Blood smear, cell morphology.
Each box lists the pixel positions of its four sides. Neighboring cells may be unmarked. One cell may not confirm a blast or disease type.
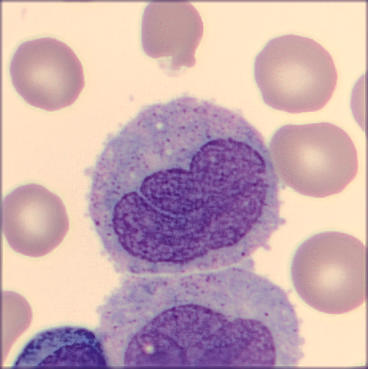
left=85, top=95, right=278, bottom=280: monocyte
left=122, top=292, right=308, bottom=369: monocyte